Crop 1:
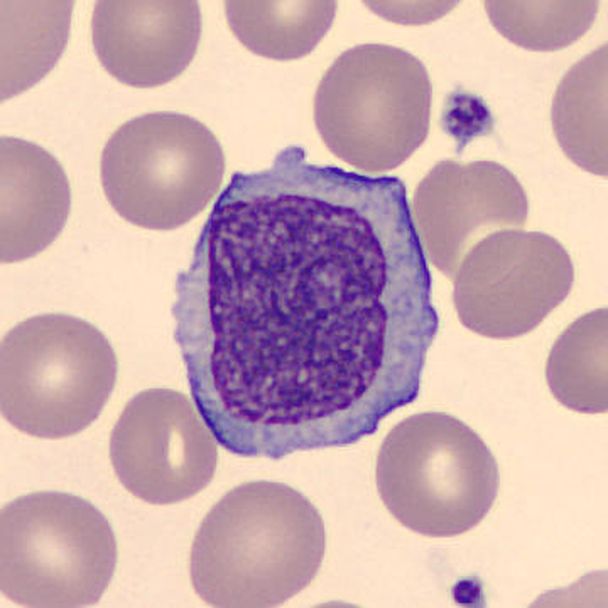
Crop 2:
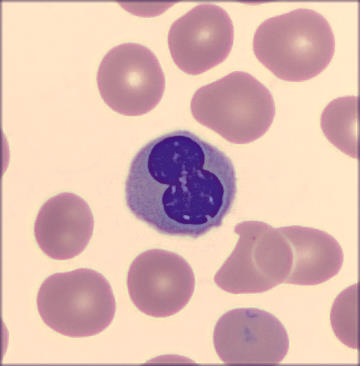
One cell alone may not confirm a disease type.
Cells from blood smears; they may come from different patients.
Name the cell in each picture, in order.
Crop 1: marginal zone lymphoma cell
Crop 2: erythroblast